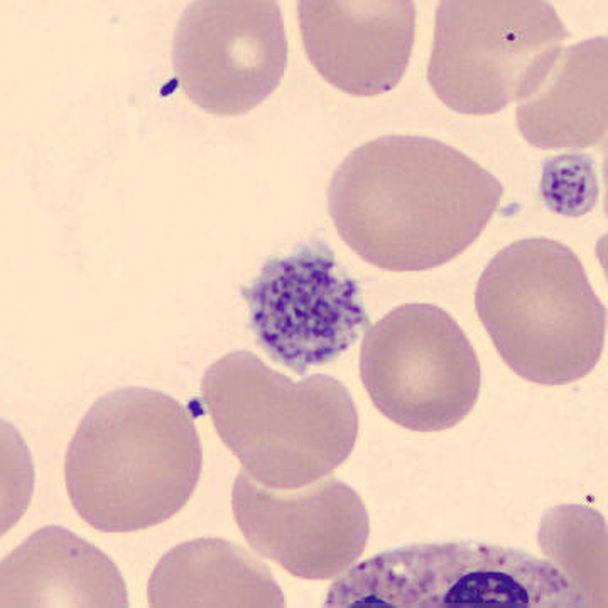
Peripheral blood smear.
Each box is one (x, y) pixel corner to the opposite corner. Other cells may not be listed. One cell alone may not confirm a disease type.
(247, 242) to (365, 373): giant platelet